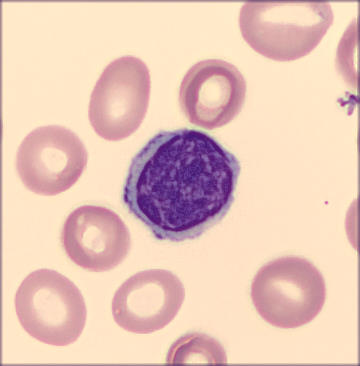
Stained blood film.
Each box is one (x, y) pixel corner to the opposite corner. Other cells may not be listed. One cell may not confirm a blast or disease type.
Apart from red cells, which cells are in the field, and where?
Chronic lymphocytic leukemia cell: (123, 127) to (240, 243)